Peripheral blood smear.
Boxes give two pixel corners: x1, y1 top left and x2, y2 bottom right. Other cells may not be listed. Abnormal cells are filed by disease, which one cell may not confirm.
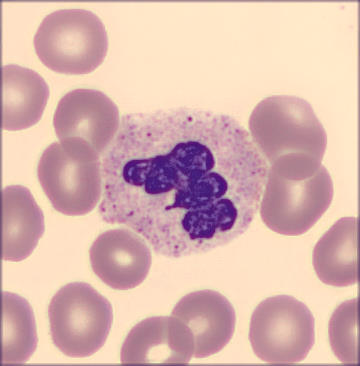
x1=99 y1=102 x2=266 y2=258: neutrophil